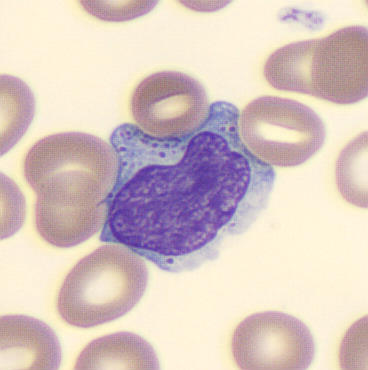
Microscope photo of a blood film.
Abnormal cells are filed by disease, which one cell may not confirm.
Large granular lymphocyte.